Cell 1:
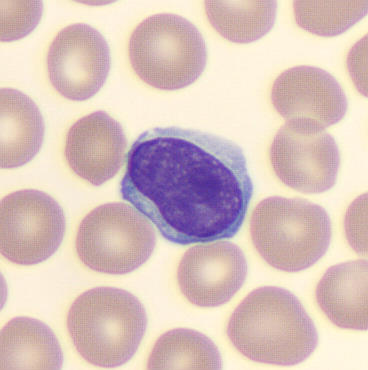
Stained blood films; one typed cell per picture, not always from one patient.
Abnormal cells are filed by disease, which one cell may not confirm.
Chronic lymphocytic leukemia cell.
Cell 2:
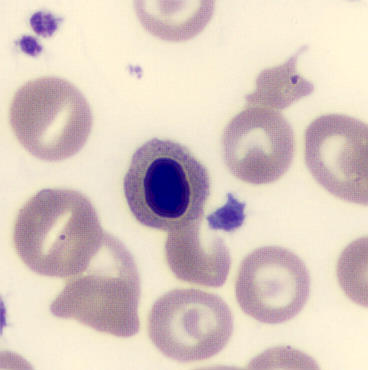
Erythroblast.
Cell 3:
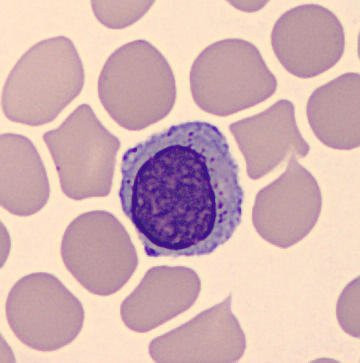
Large granular lymphocyte.